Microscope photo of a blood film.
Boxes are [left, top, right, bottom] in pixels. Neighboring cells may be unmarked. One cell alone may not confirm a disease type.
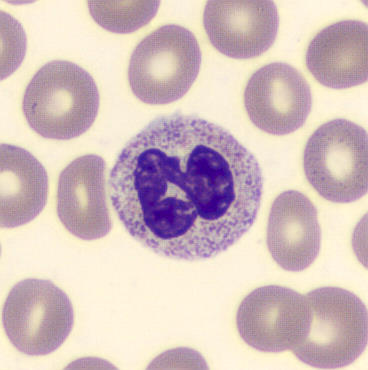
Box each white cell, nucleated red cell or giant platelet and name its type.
Neutrophil: [104, 110, 267, 263]